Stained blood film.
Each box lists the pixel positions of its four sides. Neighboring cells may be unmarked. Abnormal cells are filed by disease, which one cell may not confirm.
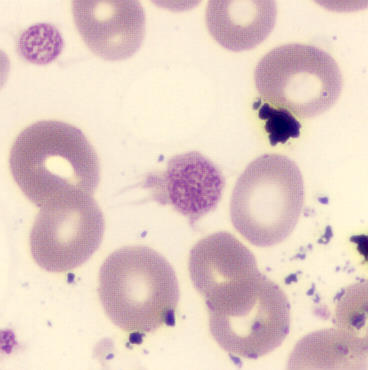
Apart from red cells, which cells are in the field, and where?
Giant platelet: left=142, top=135, right=227, bottom=229